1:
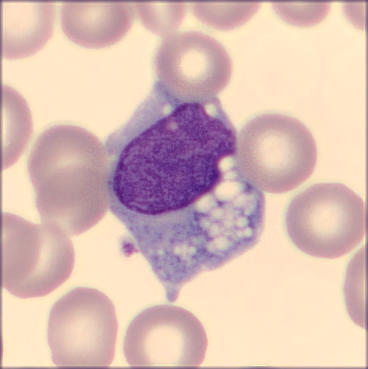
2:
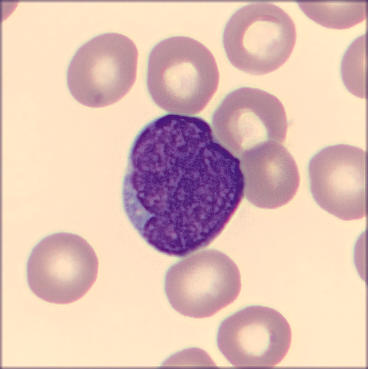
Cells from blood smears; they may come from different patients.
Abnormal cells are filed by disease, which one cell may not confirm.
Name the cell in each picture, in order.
1: monocyte
2: lymphoblast